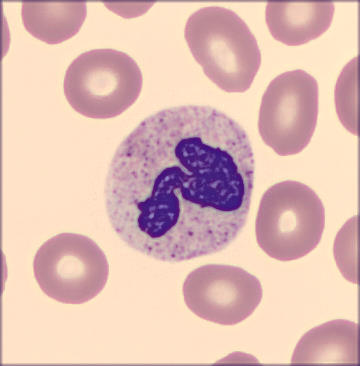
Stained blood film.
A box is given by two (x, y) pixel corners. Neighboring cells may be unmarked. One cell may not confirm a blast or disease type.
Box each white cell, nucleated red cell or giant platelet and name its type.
Neutrophil: (102, 104)-(254, 264)